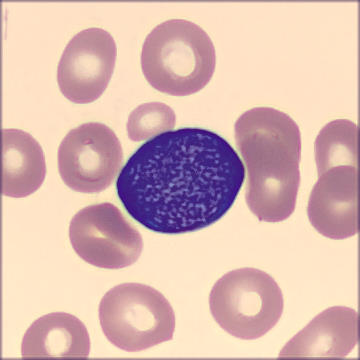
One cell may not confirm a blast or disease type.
Stained blood film.
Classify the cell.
The cell is an undifferentiated blast.